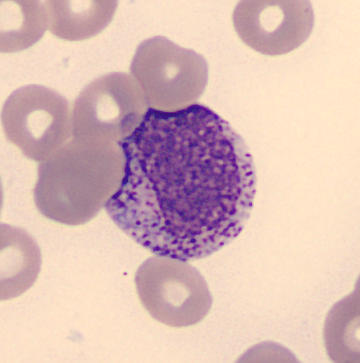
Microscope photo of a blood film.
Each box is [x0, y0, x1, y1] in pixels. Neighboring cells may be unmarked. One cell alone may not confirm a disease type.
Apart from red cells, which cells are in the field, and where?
Myelocyte: [103, 99, 259, 261]